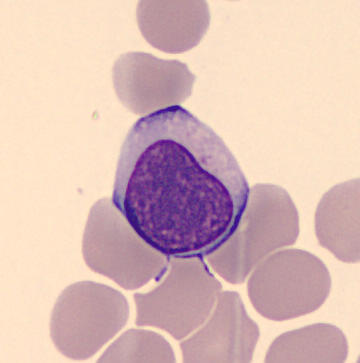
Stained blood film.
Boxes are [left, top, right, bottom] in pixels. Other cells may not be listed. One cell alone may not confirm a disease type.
Hyperbasophilic/activated lymphocyte: [110, 104, 249, 263]